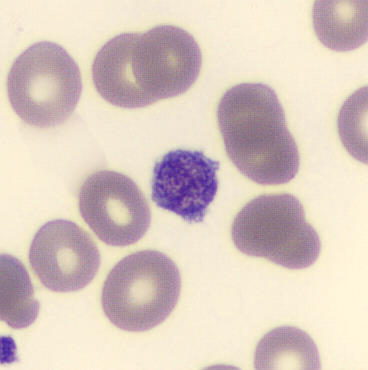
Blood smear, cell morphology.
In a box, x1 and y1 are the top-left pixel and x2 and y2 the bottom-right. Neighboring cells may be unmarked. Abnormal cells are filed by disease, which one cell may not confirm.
Giant platelet: x1=150 y1=145 x2=220 y2=222